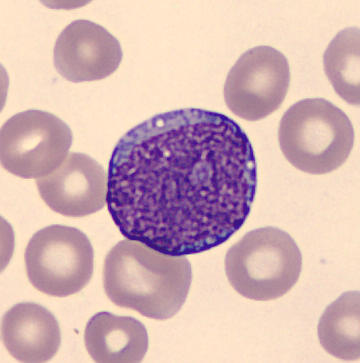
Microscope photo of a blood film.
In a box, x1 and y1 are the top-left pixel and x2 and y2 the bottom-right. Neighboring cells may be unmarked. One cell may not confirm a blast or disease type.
x1=105 y1=104 x2=259 y2=256: lymphoblast